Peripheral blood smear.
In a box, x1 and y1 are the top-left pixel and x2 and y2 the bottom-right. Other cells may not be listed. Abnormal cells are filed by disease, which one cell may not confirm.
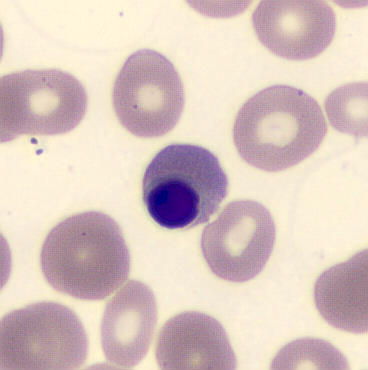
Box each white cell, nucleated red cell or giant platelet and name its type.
Erythroblast: x1=138 y1=141 x2=229 y2=230